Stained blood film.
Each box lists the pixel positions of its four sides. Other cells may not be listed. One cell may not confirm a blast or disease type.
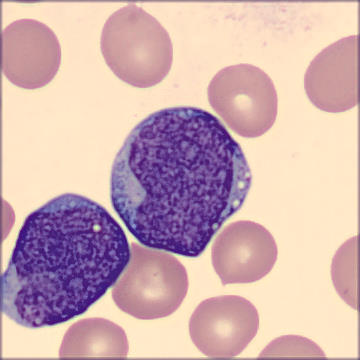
Undifferentiated blast: left=2, top=191, right=129, bottom=327
Undifferentiated blast: left=110, top=105, right=251, bottom=258